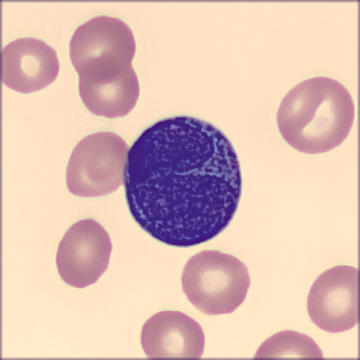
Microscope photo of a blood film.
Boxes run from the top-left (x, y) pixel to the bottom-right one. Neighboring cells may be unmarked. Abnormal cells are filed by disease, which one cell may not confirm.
(122, 113) to (245, 249): acute promyelocytic leukemia (AML-M3) cell